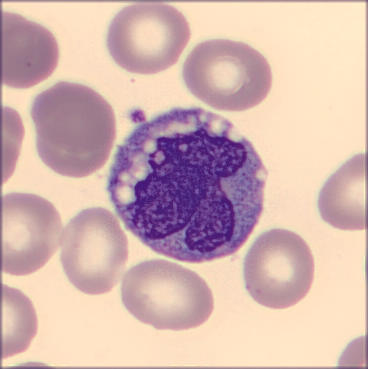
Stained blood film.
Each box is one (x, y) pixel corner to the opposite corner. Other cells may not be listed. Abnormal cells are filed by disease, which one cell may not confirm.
(106, 106) to (267, 264): monocyte